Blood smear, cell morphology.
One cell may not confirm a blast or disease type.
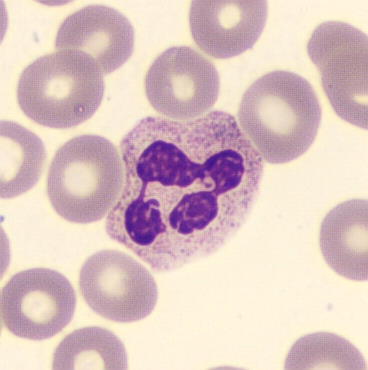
Neutrophil.